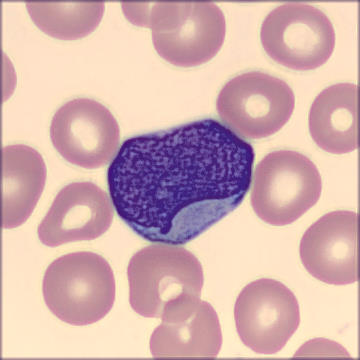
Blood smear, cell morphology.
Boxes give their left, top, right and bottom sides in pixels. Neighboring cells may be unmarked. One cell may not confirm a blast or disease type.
left=105, top=116, right=257, bottom=248: myeloblast